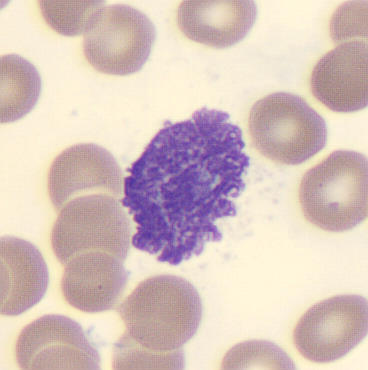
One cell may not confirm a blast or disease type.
Microscope photo of a blood film.
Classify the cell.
Lysed cell.